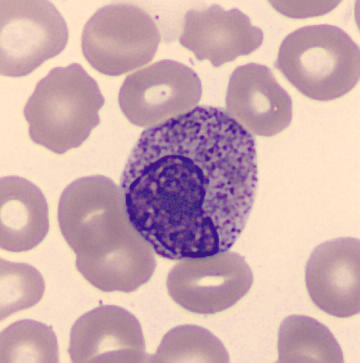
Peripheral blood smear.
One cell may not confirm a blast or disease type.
Cell type: metamyelocyte.